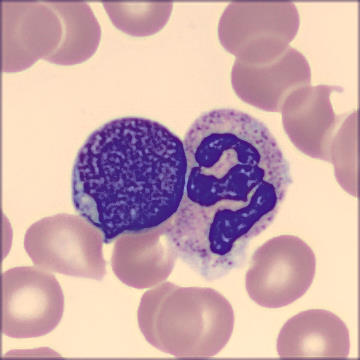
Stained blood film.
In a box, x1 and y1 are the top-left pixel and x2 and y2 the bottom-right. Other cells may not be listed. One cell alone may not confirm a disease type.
Undifferentiated blast: x1=72 y1=115 x2=186 y2=245
Neutrophil: x1=183 y1=111 x2=280 y2=263